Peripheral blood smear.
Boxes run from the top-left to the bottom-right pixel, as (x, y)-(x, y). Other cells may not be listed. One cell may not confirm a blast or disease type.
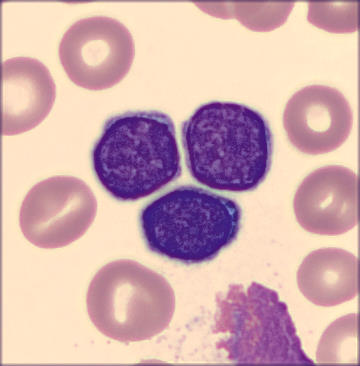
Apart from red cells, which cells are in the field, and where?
4 cells are marked: chronic lymphocytic leukemia cell (3) and lysed cell (1).
Chronic lymphocytic leukemia cell: (89, 106)-(181, 200)
Chronic lymphocytic leukemia cell: (139, 183)-(240, 265)
Chronic lymphocytic leukemia cell: (180, 99)-(273, 192)
Lysed cell: (195, 294)-(309, 366)